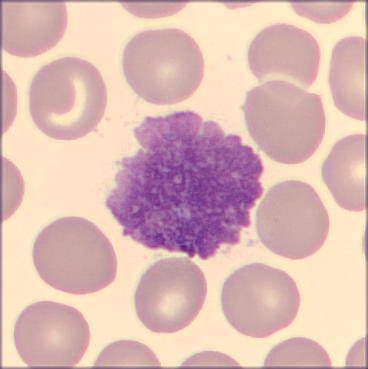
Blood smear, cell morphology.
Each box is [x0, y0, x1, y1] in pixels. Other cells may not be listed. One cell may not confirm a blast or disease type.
[105, 111, 263, 260]: lysed cell